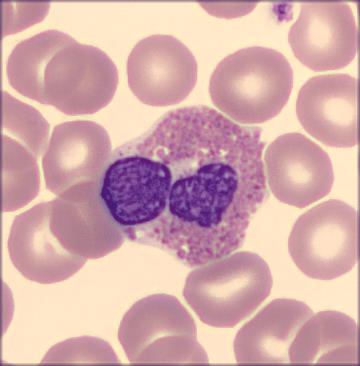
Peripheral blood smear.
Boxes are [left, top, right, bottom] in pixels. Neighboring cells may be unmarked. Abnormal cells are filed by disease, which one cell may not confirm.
[99, 105, 268, 268]: eosinophil